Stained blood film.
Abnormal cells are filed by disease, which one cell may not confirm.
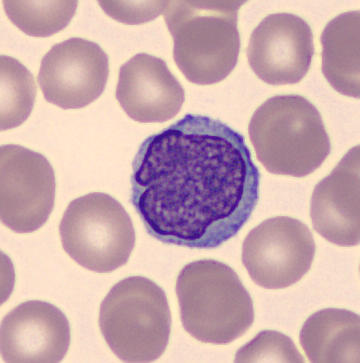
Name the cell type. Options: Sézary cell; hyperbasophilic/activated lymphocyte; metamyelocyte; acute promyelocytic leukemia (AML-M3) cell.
The cell is a hyperbasophilic/activated lymphocyte.